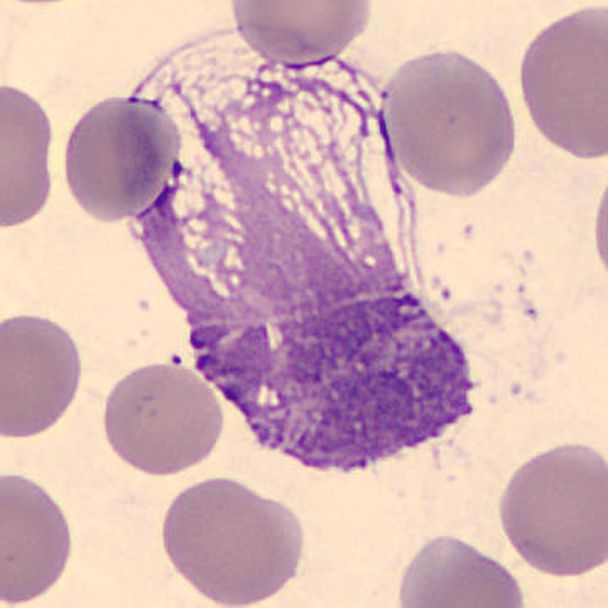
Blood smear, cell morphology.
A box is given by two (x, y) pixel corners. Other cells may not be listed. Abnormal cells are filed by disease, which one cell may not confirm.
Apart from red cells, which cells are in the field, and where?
Lysed cell: (141, 26)-(476, 474)